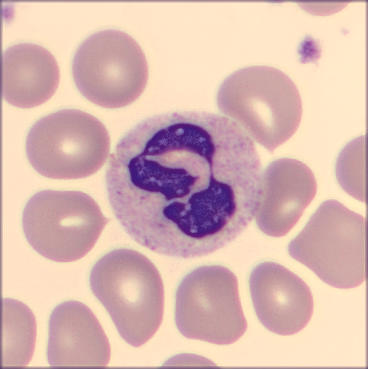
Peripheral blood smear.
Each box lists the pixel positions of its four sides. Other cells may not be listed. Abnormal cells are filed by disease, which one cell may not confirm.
left=104, top=106, right=261, bottom=259: neutrophil